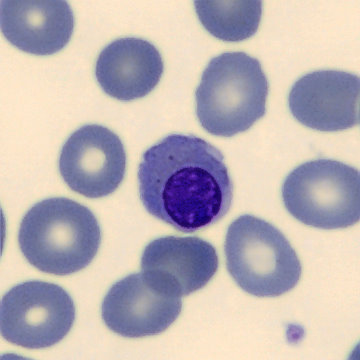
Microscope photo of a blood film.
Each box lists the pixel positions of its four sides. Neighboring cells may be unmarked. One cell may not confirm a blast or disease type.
left=136, top=130, right=235, bottom=232: erythroblast
left=340, top=331, right=359, bottom=359: erythroblast